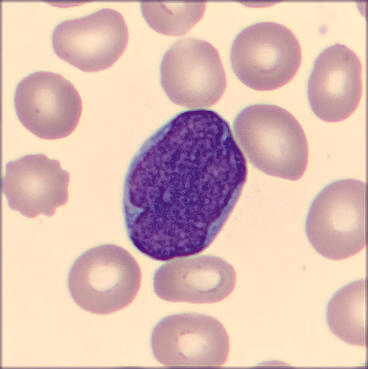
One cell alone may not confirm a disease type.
Microscope photo of a blood film.
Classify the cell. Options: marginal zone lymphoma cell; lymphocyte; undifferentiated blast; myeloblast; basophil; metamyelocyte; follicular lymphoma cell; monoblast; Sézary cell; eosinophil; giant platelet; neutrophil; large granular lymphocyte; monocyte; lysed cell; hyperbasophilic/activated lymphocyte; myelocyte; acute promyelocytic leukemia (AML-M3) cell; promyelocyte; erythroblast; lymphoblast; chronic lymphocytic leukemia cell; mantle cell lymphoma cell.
Lymphoblast.